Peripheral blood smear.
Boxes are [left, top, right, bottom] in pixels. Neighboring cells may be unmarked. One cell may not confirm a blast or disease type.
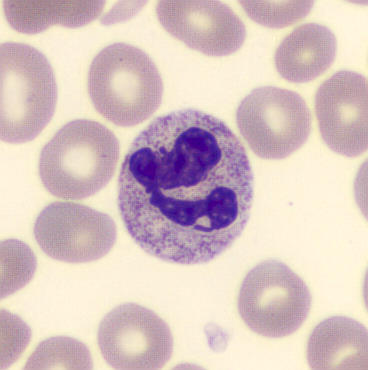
[115, 107, 258, 267]: neutrophil